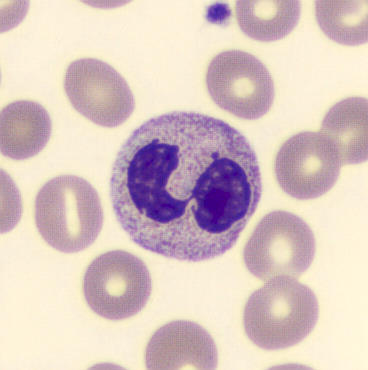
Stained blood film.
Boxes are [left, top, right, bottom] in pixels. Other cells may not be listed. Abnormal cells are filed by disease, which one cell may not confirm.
Neutrophil: [108, 109, 264, 264]